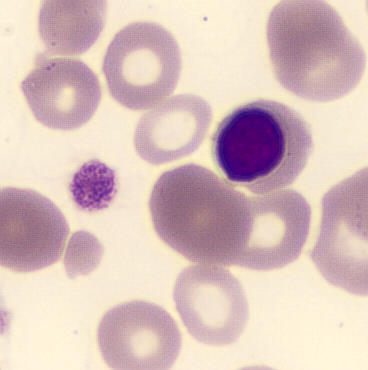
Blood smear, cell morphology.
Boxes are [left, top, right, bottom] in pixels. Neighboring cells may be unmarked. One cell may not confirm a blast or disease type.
Giant platelet: [39, 149, 140, 242]